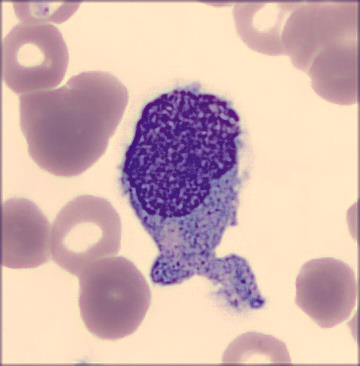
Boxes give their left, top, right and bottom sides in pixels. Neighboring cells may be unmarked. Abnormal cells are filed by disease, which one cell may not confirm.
Stained blood film.
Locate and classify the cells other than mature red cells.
Monocyte: left=116, top=81, right=253, bottom=285